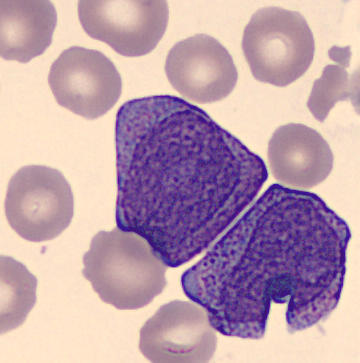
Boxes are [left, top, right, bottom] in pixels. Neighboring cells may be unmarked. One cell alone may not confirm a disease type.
Peripheral blood smear.
[113, 93, 266, 268]: acute promyelocytic leukemia (AML-M3) cell
[179, 181, 351, 337]: acute promyelocytic leukemia (AML-M3) cell